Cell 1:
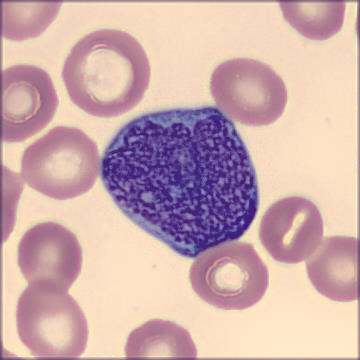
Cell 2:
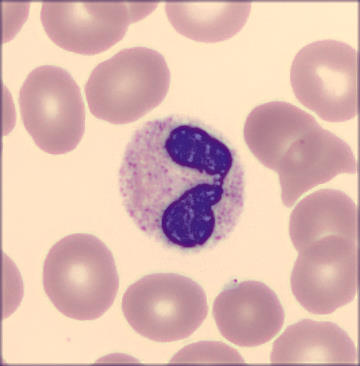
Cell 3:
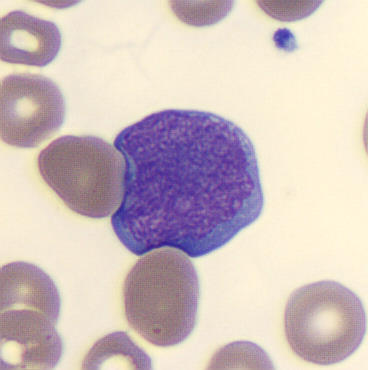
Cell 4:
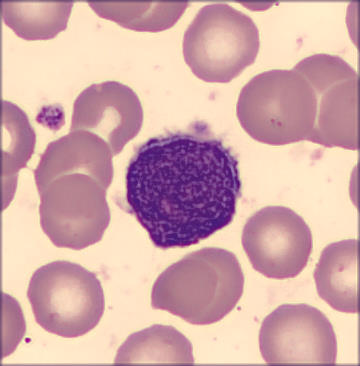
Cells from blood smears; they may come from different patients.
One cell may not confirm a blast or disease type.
Cell 1: undifferentiated blast
Cell 2: neutrophil
Cell 3: myeloblast
Cell 4: mantle cell lymphoma cell